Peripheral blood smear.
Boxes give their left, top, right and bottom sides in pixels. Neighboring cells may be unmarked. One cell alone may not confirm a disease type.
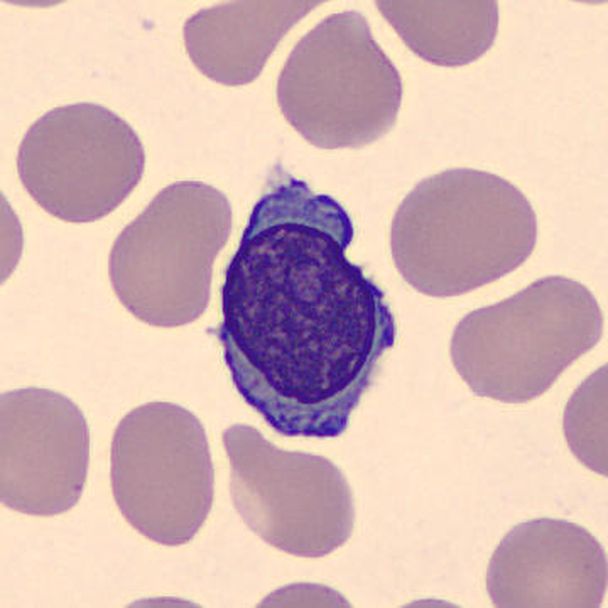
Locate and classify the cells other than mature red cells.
Lymphocyte: left=214, top=174, right=399, bottom=442